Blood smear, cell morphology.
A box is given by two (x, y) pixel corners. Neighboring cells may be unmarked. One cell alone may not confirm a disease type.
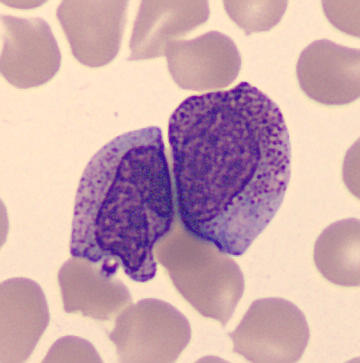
Promyelocyte: (164, 80)-(293, 255)